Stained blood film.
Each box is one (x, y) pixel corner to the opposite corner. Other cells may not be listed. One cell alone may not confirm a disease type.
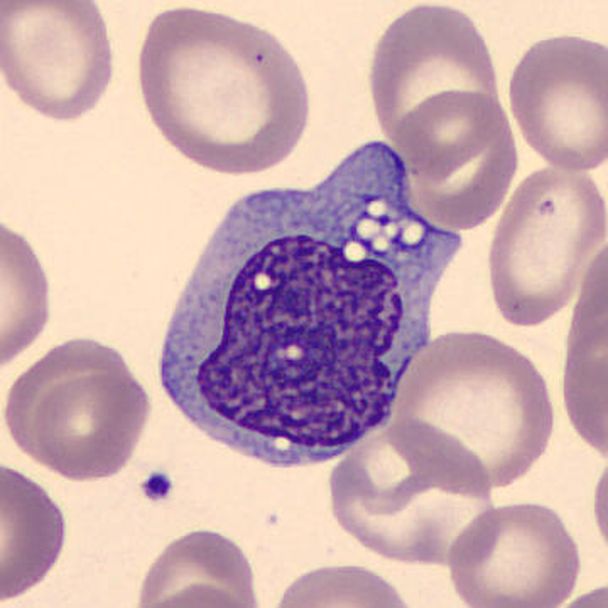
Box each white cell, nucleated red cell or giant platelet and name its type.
Monoblast: (160, 143) to (455, 473)